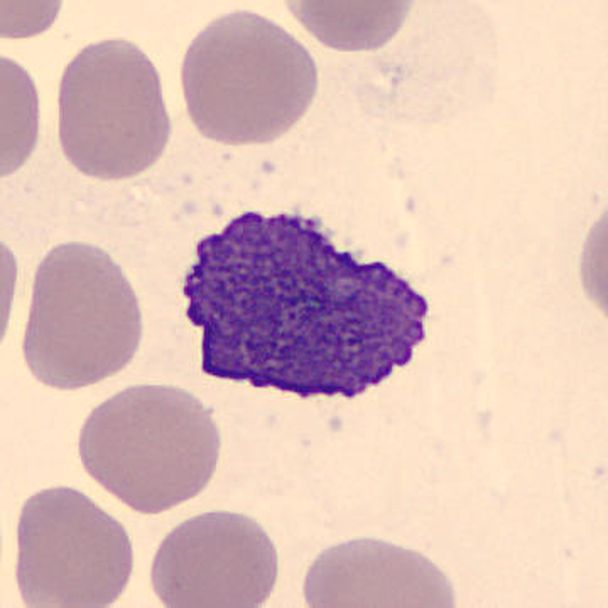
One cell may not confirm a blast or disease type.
Microscope photo of a blood film.
Lysed cell.